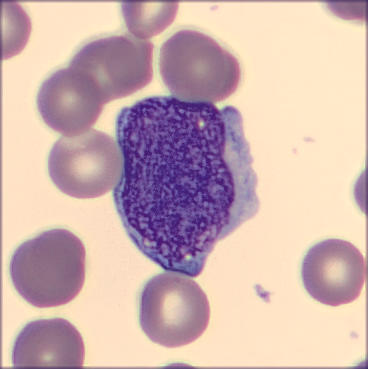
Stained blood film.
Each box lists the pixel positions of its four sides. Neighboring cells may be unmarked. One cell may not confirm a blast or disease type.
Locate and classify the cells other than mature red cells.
Lymphoblast: left=108, top=94, right=259, bottom=277